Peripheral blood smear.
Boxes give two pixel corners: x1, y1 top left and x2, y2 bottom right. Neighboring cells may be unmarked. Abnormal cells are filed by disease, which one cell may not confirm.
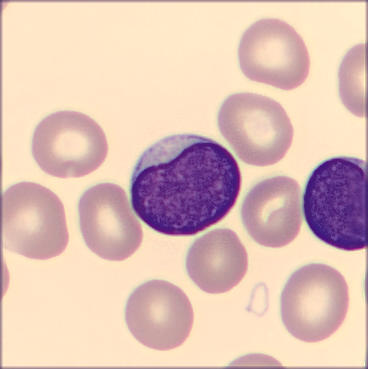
Chronic lymphocytic leukemia cell: x1=128 y1=132 x2=241 y2=237
Chronic lymphocytic leukemia cell: x1=300 y1=154 x2=365 y2=250